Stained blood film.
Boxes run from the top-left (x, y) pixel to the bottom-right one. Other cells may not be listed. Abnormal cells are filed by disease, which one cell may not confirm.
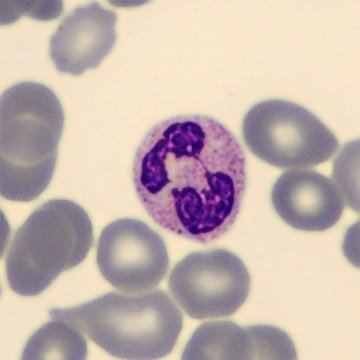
Neutrophil: (130, 111) to (250, 244)